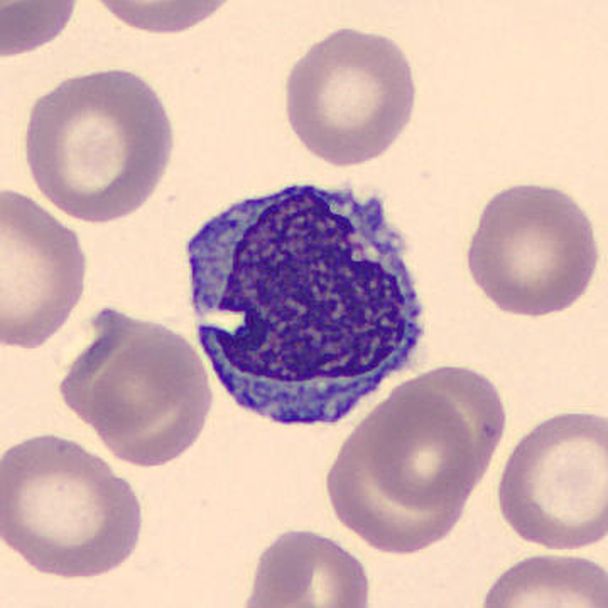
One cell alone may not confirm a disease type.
Blood smear, cell morphology.
Cell type: lymphocyte.